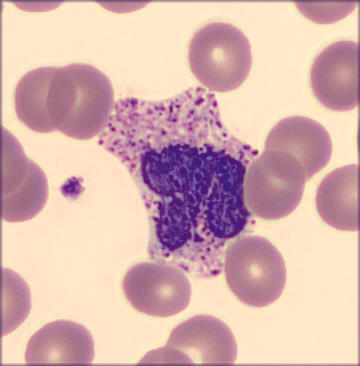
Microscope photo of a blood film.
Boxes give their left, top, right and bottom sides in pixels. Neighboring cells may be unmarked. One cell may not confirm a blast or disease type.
Basophil: left=99, top=86, right=256, bottom=283